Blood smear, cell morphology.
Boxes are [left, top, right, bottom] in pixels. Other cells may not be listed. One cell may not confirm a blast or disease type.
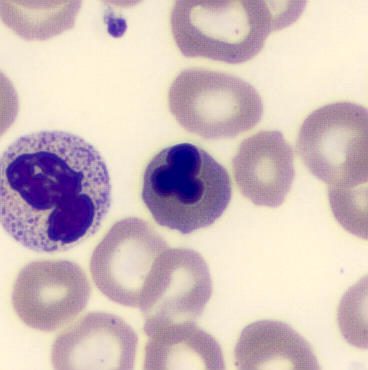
Erythroblast: [140, 139, 232, 235]